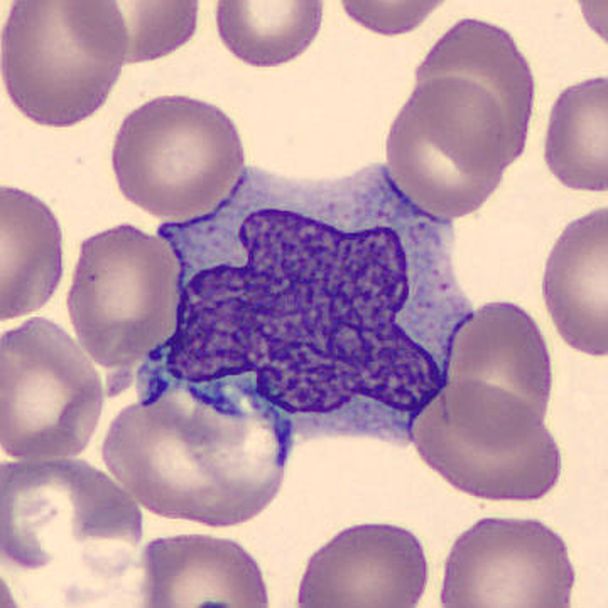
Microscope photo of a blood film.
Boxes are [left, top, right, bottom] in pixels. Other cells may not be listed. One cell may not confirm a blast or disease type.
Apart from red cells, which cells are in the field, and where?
Monocyte: [110, 164, 468, 502]